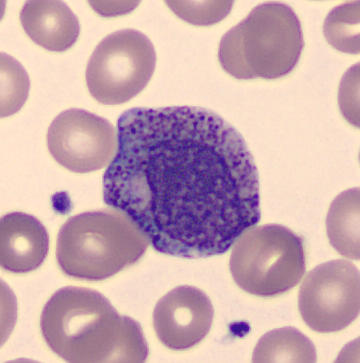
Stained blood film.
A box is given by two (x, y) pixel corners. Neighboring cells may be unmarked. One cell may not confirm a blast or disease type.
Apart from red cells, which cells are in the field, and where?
Promyelocyte: (101, 104)-(262, 259)